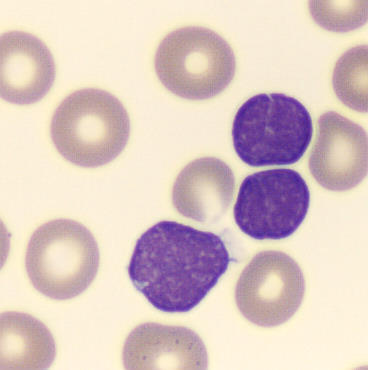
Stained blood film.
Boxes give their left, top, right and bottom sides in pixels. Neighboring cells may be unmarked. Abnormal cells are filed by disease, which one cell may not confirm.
3 cells are marked: follicular lymphoma cell (3).
Follicular lymphoma cell: left=125, top=216, right=230, bottom=314
Follicular lymphoma cell: left=229, top=90, right=314, bottom=167
Follicular lymphoma cell: left=232, top=167, right=311, bottom=241